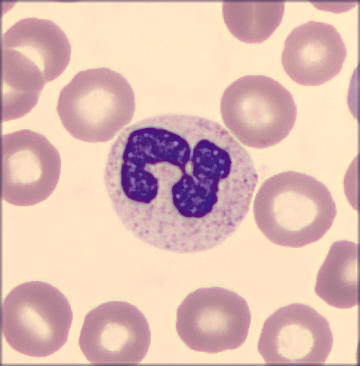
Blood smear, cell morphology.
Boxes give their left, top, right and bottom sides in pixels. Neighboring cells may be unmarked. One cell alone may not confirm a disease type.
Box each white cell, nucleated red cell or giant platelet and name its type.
Neutrophil: left=101, top=111, right=254, bottom=256